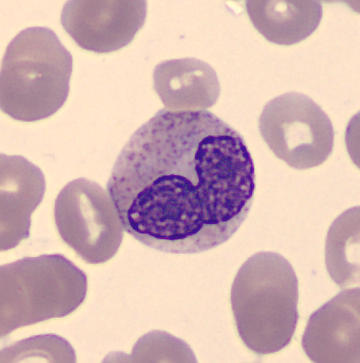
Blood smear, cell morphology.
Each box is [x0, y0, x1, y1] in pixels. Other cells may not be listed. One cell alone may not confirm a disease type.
Metamyelocyte: [106, 106, 257, 255]